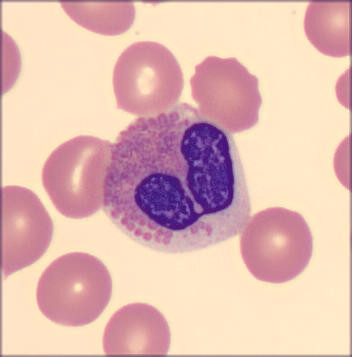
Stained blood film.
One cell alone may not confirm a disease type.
The cell is an eosinophil.